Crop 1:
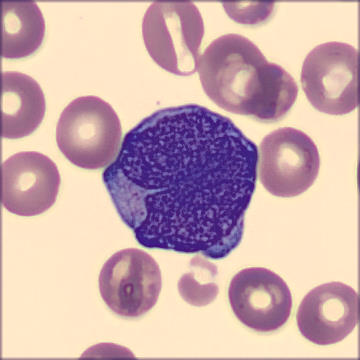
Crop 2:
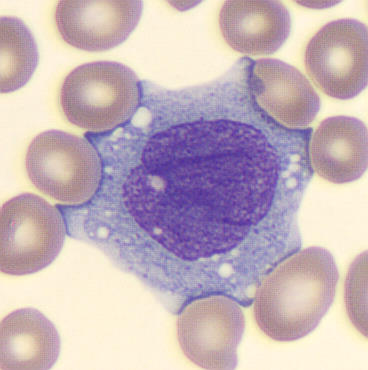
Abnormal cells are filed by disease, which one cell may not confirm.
Stained blood films; one typed cell per picture, not always from one patient.
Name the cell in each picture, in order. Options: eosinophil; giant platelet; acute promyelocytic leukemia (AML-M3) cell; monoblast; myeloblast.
Crop 1: acute promyelocytic leukemia (AML-M3) cell
Crop 2: monoblast